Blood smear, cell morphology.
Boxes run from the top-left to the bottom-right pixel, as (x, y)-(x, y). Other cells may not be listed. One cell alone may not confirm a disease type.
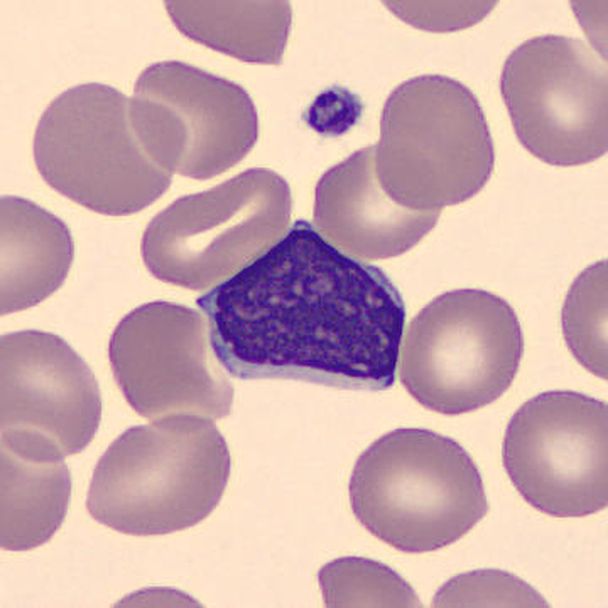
Chronic lymphocytic leukemia cell: (203, 224)-(407, 397)